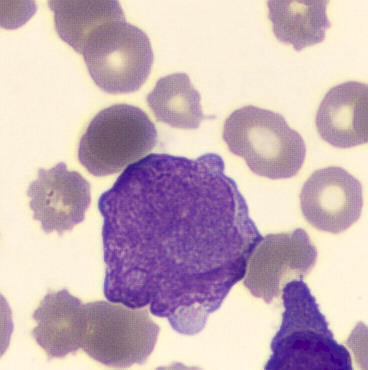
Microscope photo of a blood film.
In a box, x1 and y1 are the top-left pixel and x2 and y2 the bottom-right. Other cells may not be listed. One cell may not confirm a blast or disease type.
Acute promyelocytic leukemia (AML-M3) cell: x1=96 y1=151 x2=260 y2=334